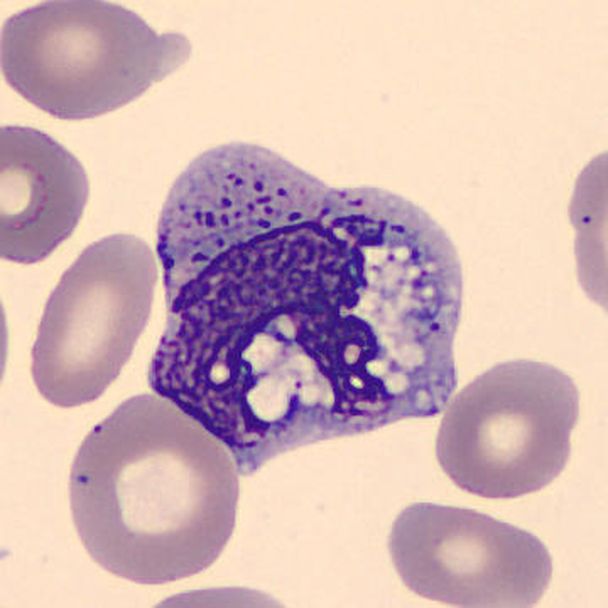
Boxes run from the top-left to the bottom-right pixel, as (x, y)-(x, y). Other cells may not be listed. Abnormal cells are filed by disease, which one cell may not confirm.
Stained blood film.
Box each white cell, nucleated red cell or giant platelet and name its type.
Monocyte: (151, 140)-(458, 475)